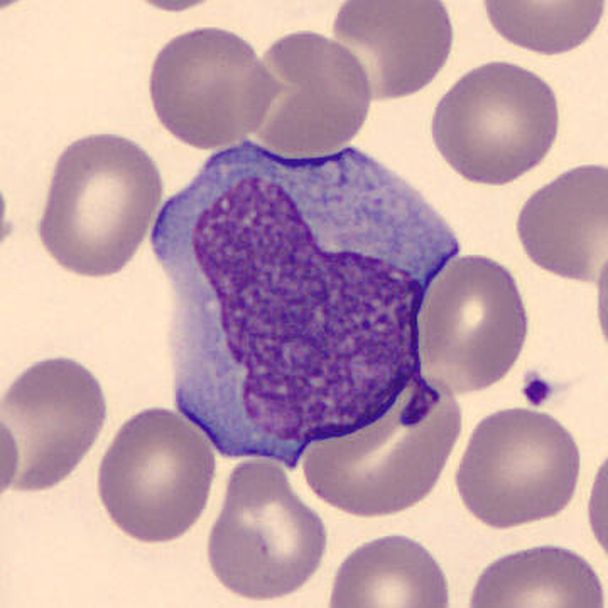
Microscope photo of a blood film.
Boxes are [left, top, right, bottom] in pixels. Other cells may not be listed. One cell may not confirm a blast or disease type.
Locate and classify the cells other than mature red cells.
Large granular lymphocyte: [151, 130, 460, 468]